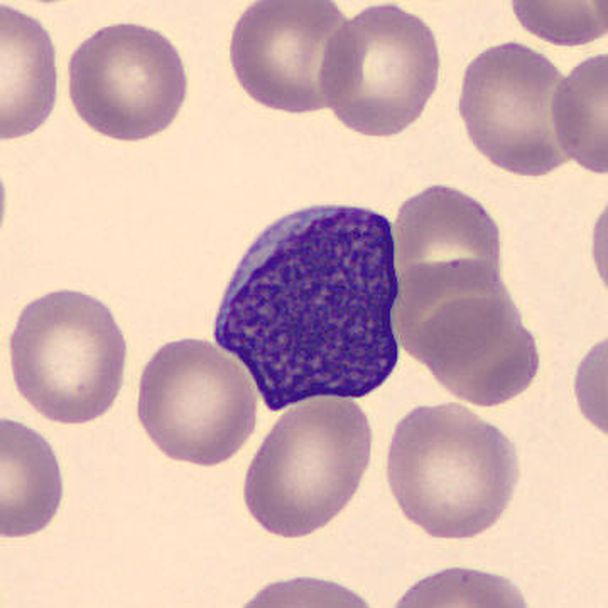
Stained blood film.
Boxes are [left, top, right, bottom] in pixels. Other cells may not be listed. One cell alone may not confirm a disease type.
Undifferentiated blast: [212, 201, 400, 411]